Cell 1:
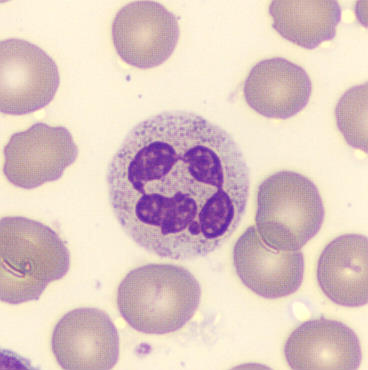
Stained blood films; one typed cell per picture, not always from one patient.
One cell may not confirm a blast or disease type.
Neutrophil.
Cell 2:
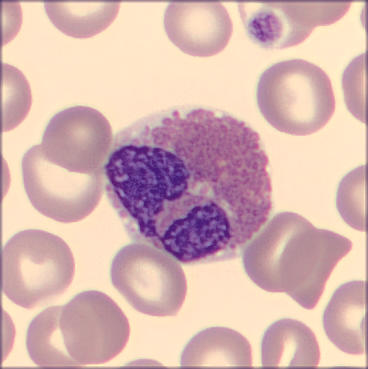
Eosinophil.
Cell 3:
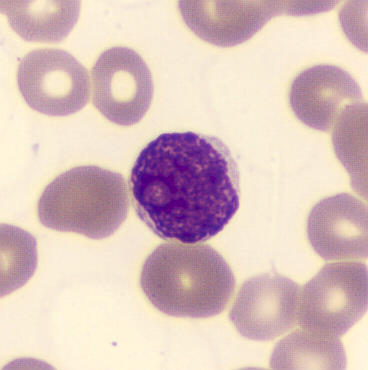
Myeloblast.
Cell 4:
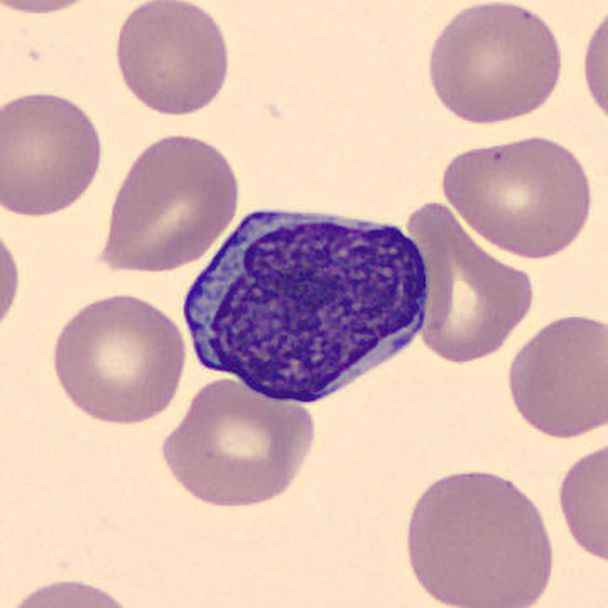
Lymphocyte.